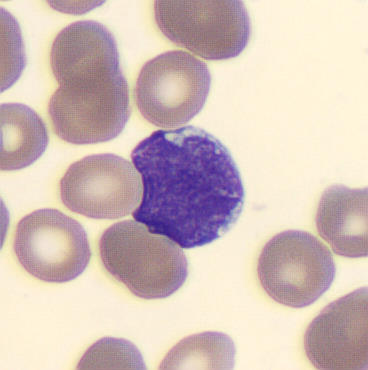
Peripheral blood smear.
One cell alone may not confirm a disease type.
Undifferentiated blast.